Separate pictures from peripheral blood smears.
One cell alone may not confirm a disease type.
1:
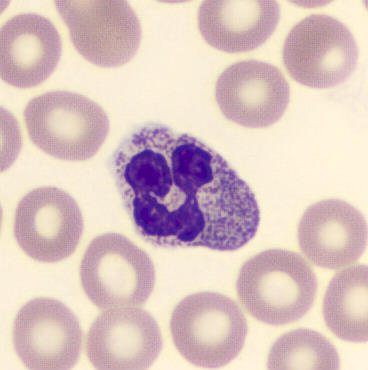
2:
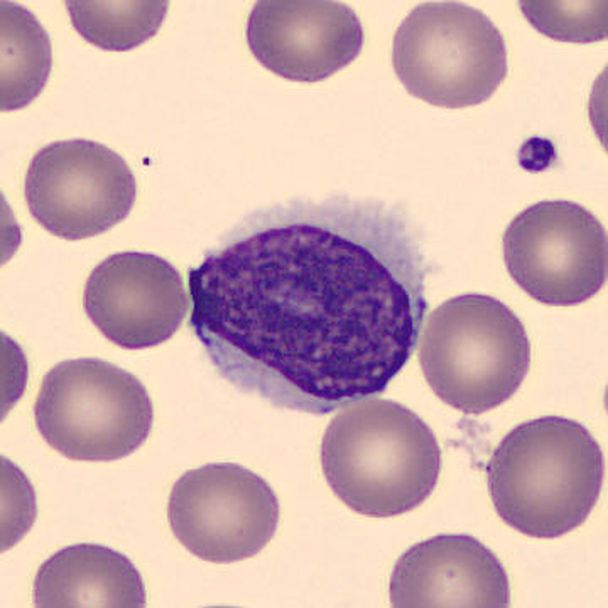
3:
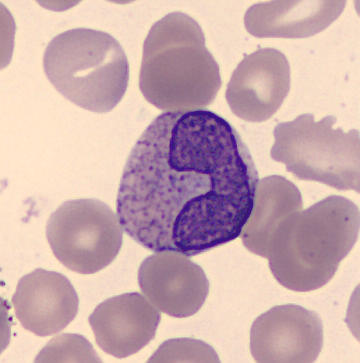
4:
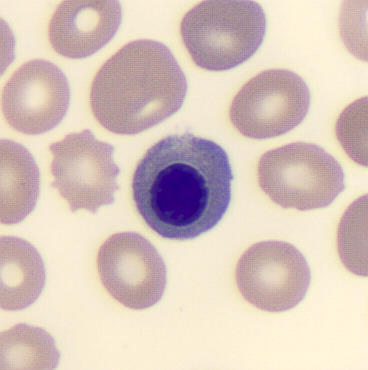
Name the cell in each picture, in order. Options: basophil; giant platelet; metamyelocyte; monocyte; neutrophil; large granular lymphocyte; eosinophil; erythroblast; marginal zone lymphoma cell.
1: neutrophil
2: marginal zone lymphoma cell
3: metamyelocyte
4: erythroblast